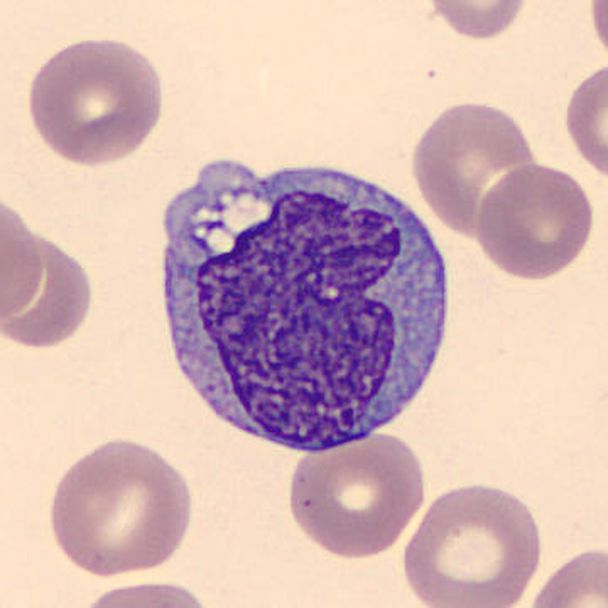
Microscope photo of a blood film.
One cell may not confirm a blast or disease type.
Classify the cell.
Monoblast.